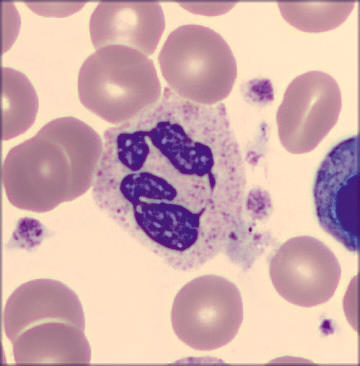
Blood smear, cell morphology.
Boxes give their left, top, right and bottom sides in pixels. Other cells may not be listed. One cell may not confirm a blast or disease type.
Neutrophil: left=93, top=97, right=246, bottom=273